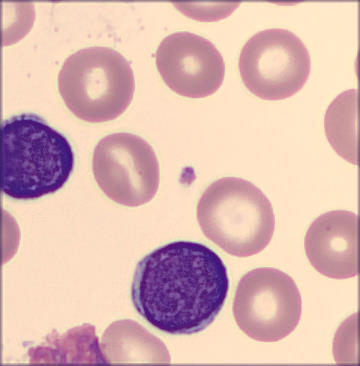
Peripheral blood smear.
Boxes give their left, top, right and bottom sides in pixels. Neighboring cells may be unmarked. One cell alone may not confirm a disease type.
left=1, top=111, right=73, bottom=200: chronic lymphocytic leukemia cell
left=130, top=237, right=229, bottom=335: chronic lymphocytic leukemia cell